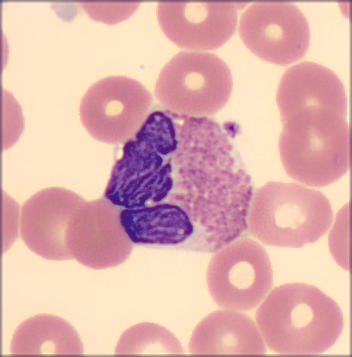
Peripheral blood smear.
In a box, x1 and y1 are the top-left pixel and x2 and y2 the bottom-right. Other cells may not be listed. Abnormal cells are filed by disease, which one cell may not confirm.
Eosinophil: x1=101 y1=107 x2=254 y2=254